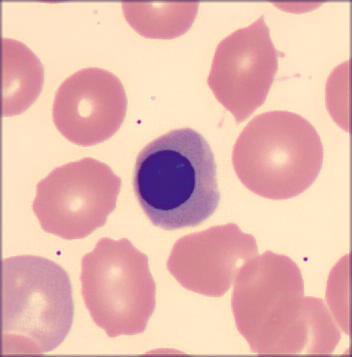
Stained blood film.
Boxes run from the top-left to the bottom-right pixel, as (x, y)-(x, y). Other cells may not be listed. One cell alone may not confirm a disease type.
(132, 128)-(220, 230): erythroblast